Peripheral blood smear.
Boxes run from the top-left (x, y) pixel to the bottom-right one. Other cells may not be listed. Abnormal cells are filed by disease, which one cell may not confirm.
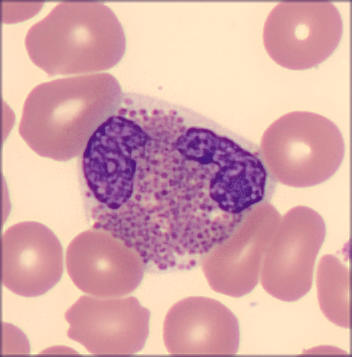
Eosinophil: (75, 92) to (268, 272)